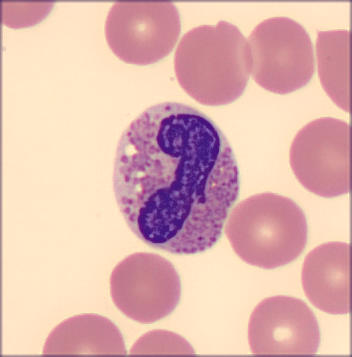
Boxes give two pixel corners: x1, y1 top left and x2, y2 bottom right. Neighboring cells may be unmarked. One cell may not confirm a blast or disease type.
Peripheral blood smear.
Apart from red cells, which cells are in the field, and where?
Eosinophil: x1=110 y1=97 x2=240 y2=257